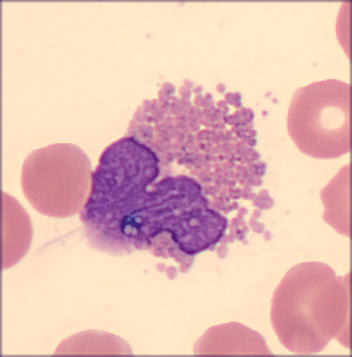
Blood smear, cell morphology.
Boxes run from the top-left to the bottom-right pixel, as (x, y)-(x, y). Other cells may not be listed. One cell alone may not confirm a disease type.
Eosinophil: (81, 77)-(267, 277)